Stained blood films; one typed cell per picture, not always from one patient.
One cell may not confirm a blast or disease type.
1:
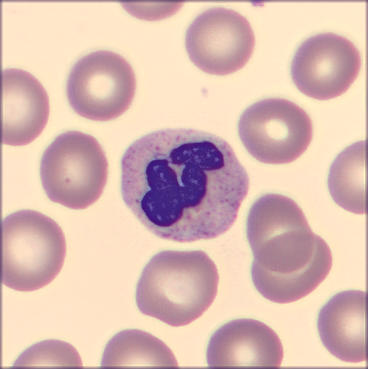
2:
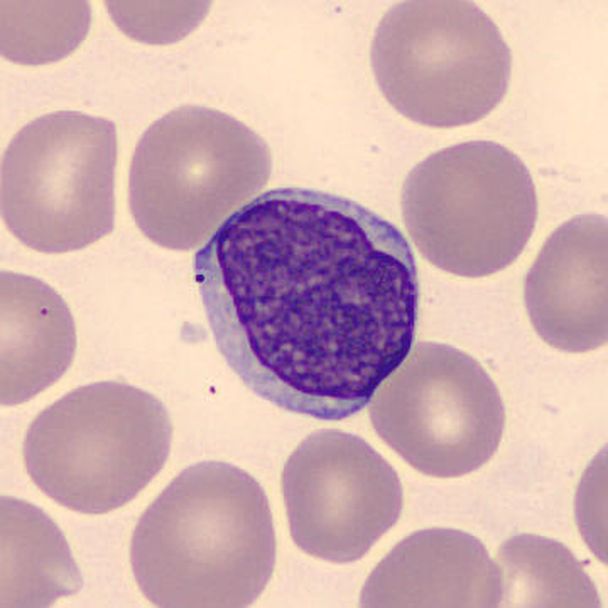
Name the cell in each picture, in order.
1: neutrophil
2: marginal zone lymphoma cell